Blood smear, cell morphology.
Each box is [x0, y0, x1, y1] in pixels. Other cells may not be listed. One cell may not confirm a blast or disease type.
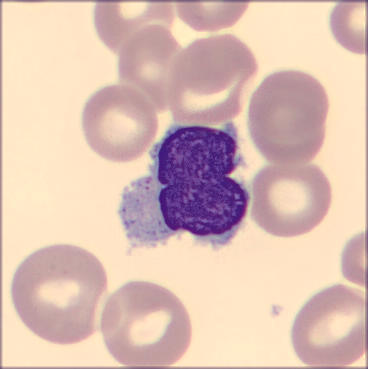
Large granular lymphocyte: [118, 122, 252, 250]